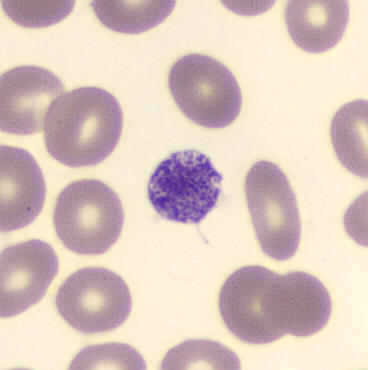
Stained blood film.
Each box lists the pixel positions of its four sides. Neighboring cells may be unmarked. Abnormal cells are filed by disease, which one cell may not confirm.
Giant platelet: left=143, top=147, right=225, bottom=225